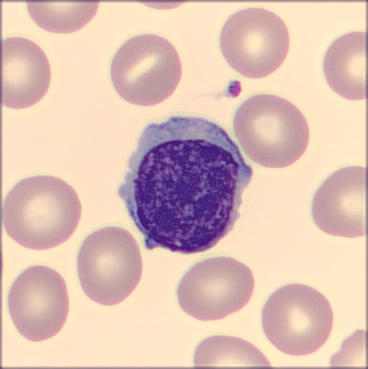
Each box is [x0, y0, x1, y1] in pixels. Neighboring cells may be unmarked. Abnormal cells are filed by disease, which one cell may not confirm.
Microscope photo of a blood film.
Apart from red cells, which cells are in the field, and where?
Chronic lymphocytic leukemia cell: [119, 116, 252, 257]